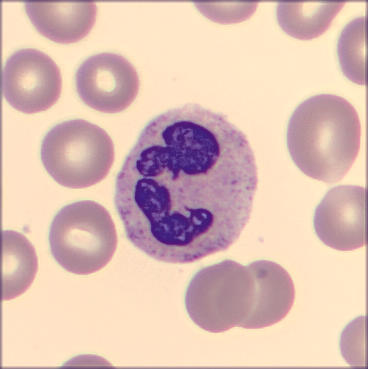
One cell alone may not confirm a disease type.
Stained blood film.
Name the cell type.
Neutrophil.